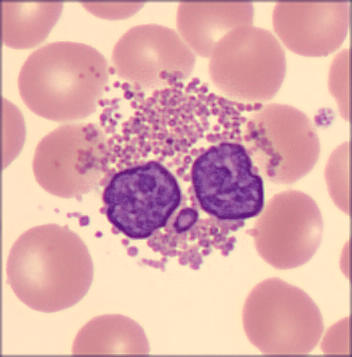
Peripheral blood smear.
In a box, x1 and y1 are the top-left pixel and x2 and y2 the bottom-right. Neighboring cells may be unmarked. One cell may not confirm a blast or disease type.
x1=97 y1=70 x2=261 y2=272: eosinophil